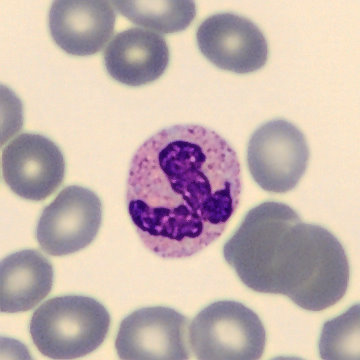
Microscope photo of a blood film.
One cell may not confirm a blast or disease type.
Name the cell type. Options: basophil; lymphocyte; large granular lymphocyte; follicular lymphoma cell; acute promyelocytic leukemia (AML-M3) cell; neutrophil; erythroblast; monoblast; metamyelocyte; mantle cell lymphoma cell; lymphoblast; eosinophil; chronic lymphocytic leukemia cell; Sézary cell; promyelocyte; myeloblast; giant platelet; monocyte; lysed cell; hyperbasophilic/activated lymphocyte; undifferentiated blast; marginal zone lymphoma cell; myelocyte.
This is a neutrophil.